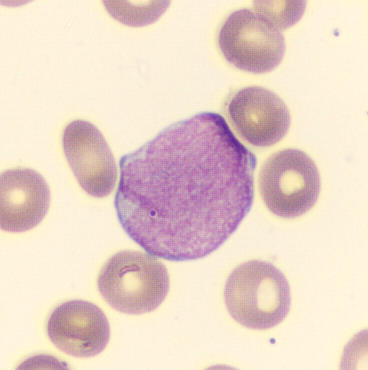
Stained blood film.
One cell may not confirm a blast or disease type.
Acute promyelocytic leukemia (AML-M3) cell.